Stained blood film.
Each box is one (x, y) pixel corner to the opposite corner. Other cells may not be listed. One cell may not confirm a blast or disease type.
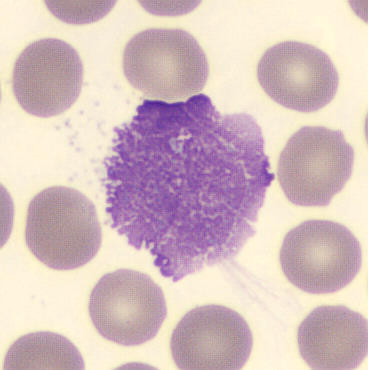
Lysed cell: (101, 90) to (272, 283)